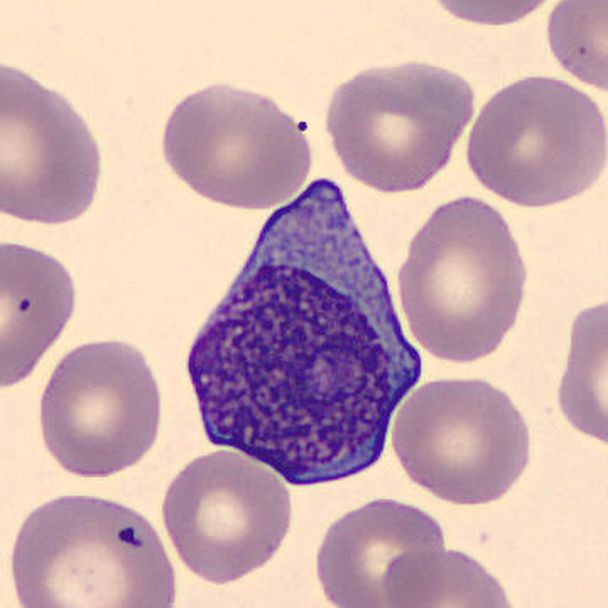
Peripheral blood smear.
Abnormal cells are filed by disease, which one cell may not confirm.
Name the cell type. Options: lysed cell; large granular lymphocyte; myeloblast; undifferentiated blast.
This is a myeloblast.